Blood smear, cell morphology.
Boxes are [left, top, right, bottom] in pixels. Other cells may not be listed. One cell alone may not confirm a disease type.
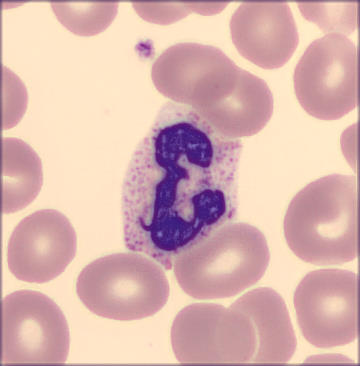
Neutrophil: [118, 102, 243, 268]